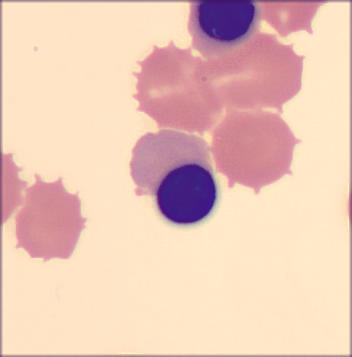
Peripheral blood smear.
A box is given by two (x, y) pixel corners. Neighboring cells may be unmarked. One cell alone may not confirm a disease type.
Erythroblast: (127, 129)-(218, 226)
Erythroblast: (185, 1)-(262, 56)